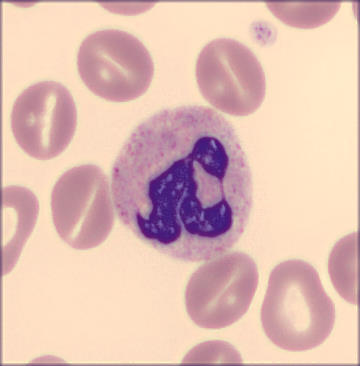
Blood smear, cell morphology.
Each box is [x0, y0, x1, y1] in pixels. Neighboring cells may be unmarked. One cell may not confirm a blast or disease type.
Neutrophil: [110, 105, 254, 264]